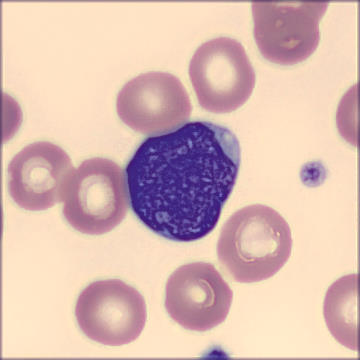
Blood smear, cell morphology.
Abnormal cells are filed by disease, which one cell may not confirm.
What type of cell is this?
This is an undifferentiated blast.